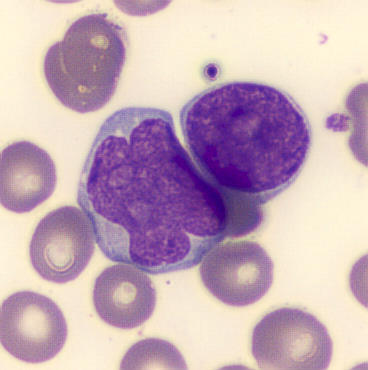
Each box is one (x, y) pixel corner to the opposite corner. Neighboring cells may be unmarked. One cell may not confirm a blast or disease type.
Stained blood film.
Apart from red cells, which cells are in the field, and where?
Monoblast: (60, 76) to (287, 263)
Monoblast: (181, 72) to (302, 217)